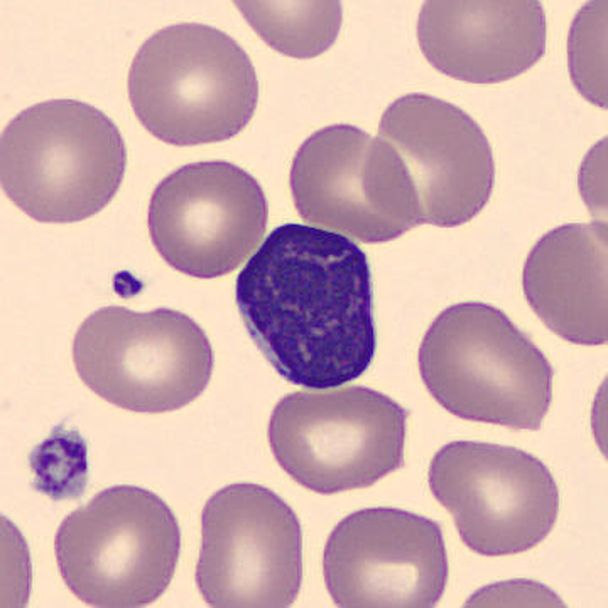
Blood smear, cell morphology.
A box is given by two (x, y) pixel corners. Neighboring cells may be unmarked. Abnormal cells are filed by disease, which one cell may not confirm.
Chronic lymphocytic leukemia cell: (235, 222)-(378, 390)